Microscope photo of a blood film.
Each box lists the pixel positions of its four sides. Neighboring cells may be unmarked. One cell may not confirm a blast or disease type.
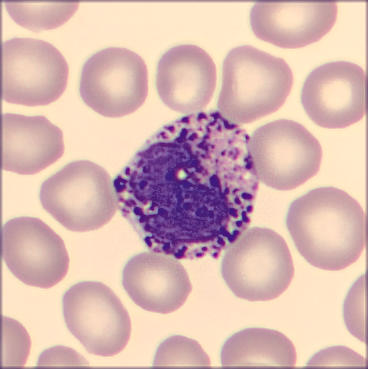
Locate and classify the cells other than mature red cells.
Basophil: left=111, top=110, right=259, bottom=261